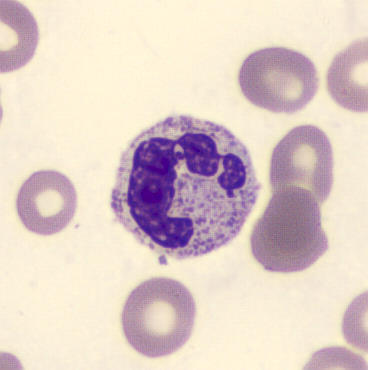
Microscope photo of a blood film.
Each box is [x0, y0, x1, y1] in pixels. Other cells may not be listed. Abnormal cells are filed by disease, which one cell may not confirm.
Neutrophil: [109, 111, 261, 262]